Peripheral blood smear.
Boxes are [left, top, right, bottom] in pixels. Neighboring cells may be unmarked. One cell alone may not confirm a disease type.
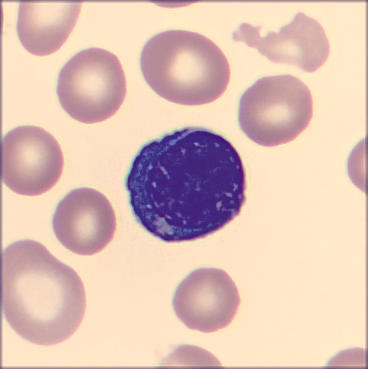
Erythroblast: [123, 124, 247, 243]